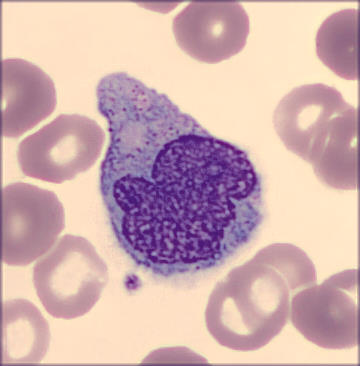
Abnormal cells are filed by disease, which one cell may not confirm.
Blood smear, cell morphology.
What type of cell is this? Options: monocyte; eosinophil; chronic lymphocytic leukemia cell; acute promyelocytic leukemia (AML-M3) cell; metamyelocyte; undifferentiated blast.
The cell is a monocyte.